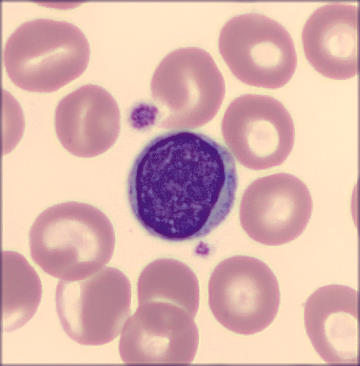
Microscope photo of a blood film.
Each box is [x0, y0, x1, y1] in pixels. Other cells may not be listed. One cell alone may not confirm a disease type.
Lymphocyte: [125, 131, 238, 242]